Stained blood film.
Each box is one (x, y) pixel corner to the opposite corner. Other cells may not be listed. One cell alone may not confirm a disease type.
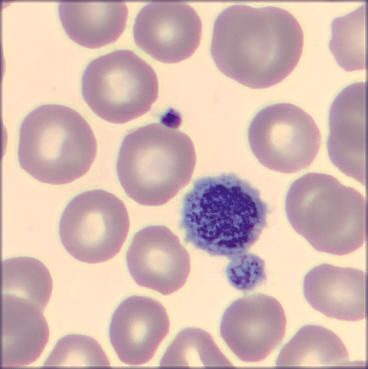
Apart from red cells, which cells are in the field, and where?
Giant platelet: (177, 170) to (269, 257)